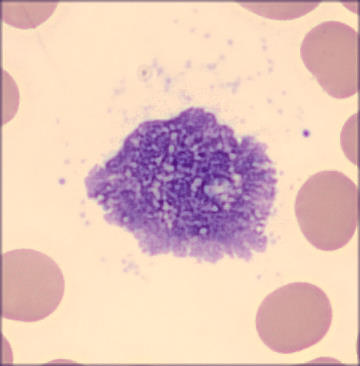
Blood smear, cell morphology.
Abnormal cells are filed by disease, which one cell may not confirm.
Lysed cell.